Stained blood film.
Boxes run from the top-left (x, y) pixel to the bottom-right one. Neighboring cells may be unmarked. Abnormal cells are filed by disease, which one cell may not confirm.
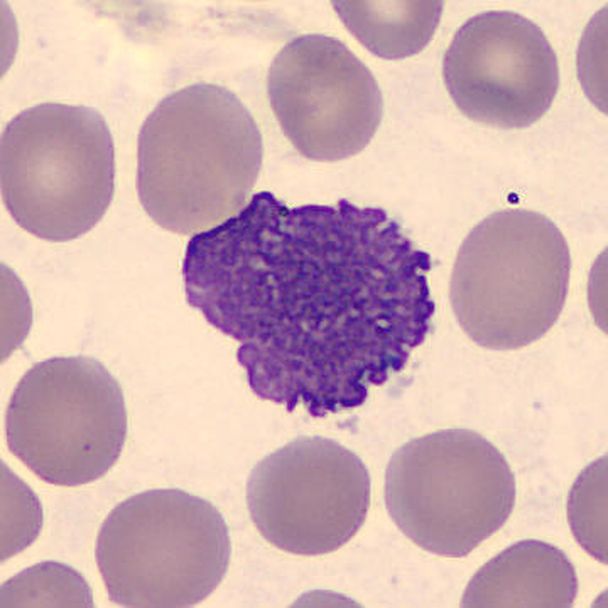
(179, 190) to (437, 424): lysed cell